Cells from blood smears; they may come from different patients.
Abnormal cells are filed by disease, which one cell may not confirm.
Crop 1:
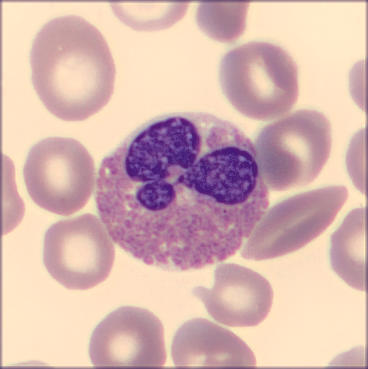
Eosinophil.
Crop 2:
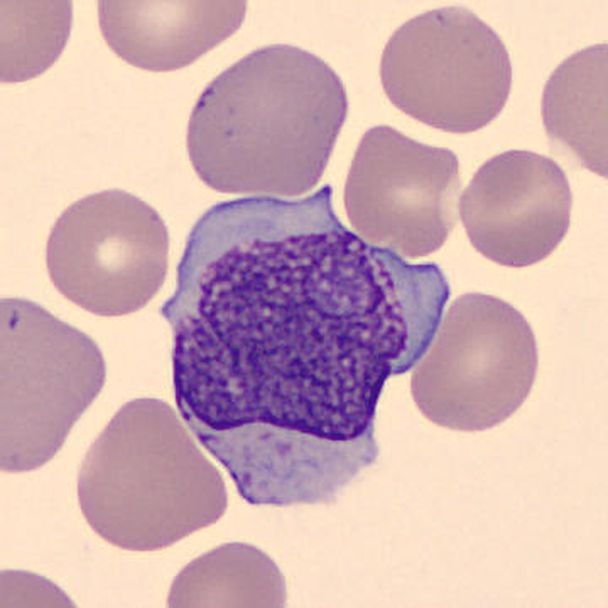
Monocyte.
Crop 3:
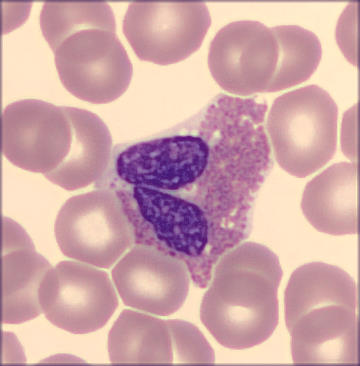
Eosinophil.